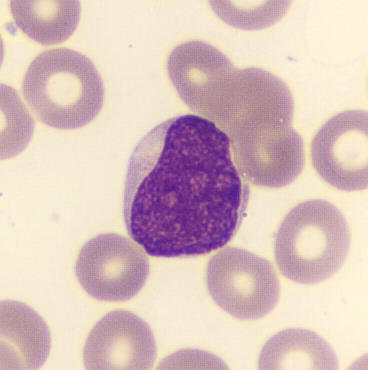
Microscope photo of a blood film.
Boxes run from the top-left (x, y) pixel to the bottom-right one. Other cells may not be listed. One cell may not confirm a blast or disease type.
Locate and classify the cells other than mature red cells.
Myeloblast: (122, 114) to (249, 260)